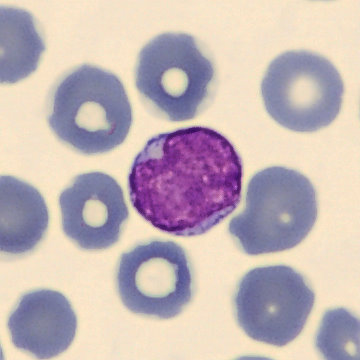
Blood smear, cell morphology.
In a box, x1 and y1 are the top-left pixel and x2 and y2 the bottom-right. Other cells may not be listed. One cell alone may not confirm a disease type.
Chronic lymphocytic leukemia cell: x1=126 y1=123 x2=245 y2=238